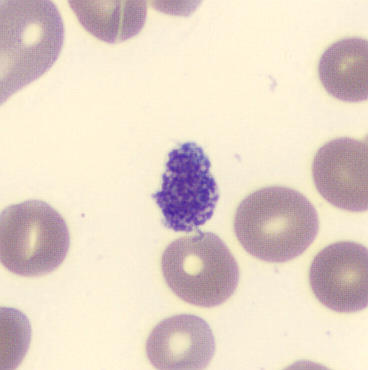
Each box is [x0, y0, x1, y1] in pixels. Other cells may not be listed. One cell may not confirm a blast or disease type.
Stained blood film.
Giant platelet: [152, 135, 220, 233]